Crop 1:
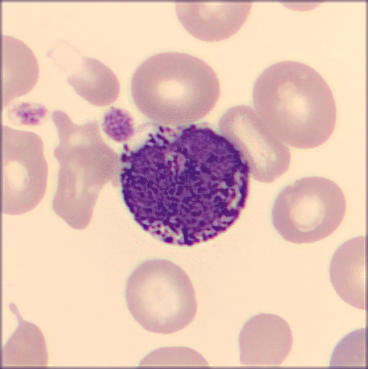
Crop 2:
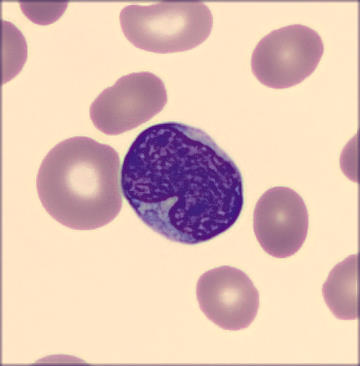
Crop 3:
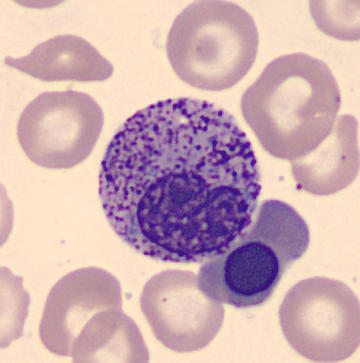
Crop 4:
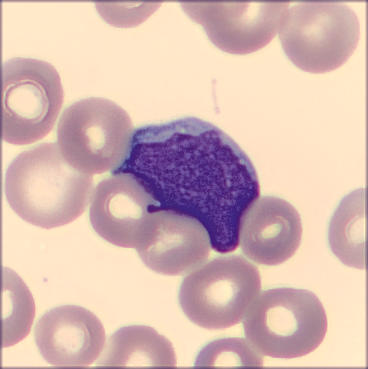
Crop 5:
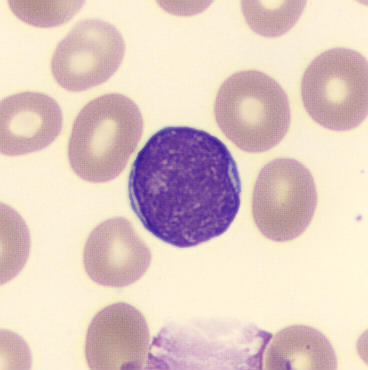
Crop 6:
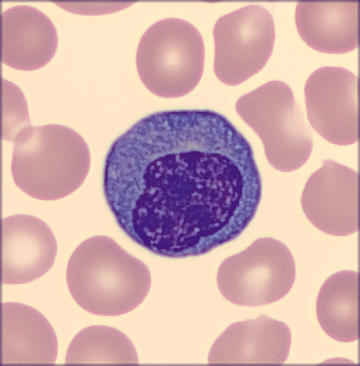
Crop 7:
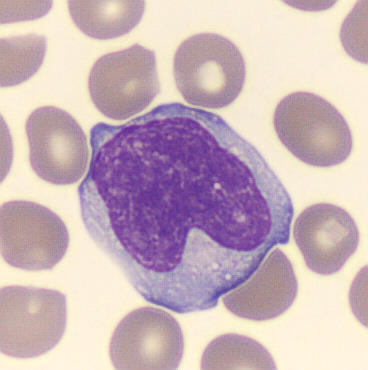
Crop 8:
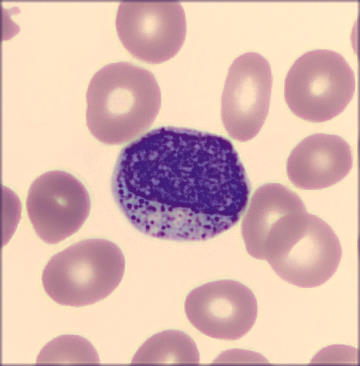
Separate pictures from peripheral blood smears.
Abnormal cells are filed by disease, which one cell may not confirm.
Crop 1: basophil
Crop 2: follicular lymphoma cell
Crop 3: metamyelocyte
Crop 4: undifferentiated blast
Crop 5: mantle cell lymphoma cell
Crop 6: hyperbasophilic/activated lymphocyte
Crop 7: hyperbasophilic/activated lymphocyte
Crop 8: myelocyte